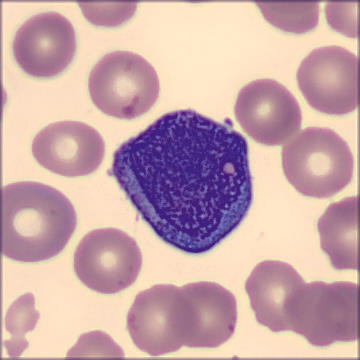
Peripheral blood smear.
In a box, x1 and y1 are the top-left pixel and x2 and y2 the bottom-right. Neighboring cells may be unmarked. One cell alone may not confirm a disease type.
Acute promyelocytic leukemia (AML-M3) cell: x1=109 y1=107 x2=256 y2=255